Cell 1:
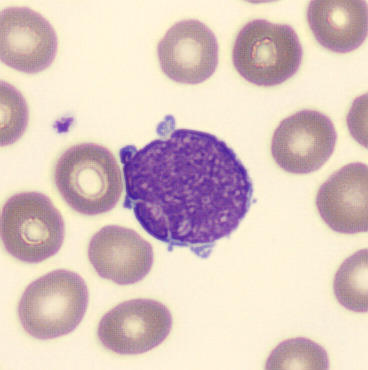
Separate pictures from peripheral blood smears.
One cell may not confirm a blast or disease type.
Lymphoblast.
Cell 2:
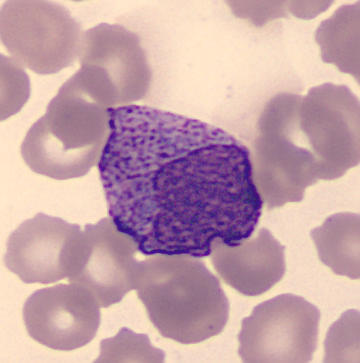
Myelocyte.